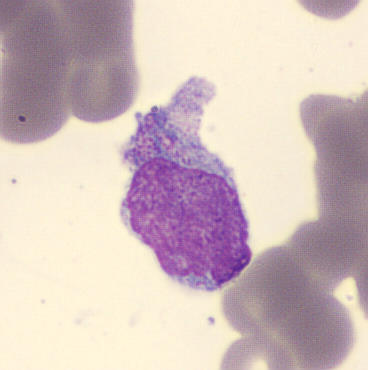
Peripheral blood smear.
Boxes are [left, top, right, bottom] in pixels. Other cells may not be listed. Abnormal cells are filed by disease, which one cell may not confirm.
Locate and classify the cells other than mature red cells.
Monoblast: [116, 96, 254, 297]